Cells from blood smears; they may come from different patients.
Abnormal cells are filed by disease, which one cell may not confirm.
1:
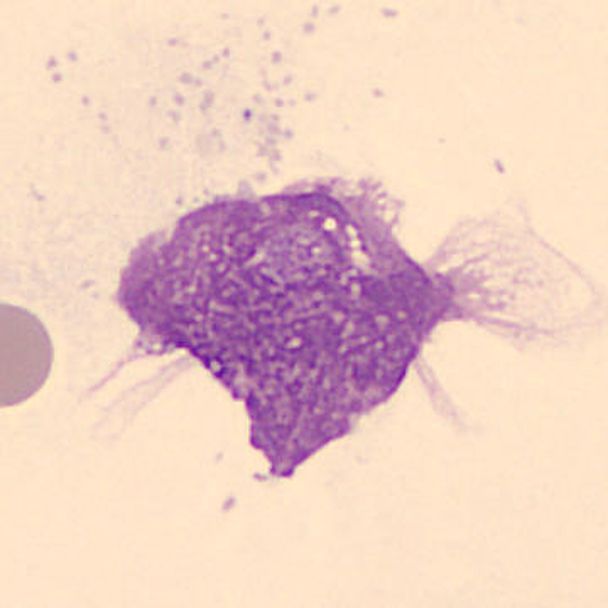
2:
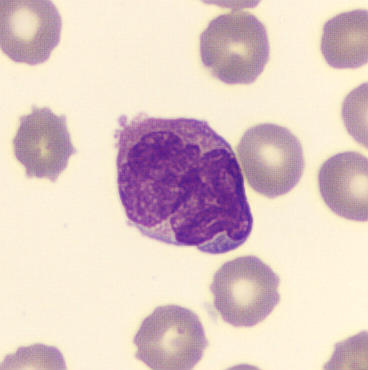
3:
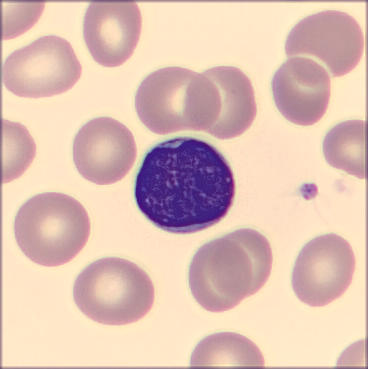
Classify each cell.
1: lysed cell
2: acute promyelocytic leukemia (AML-M3) cell
3: chronic lymphocytic leukemia cell